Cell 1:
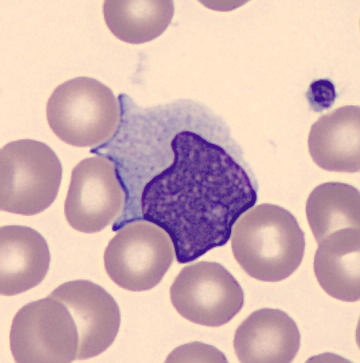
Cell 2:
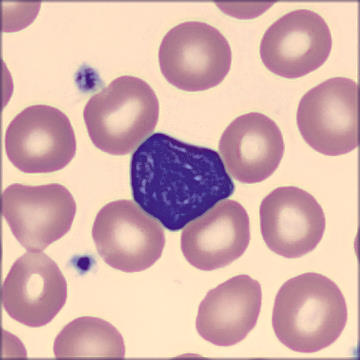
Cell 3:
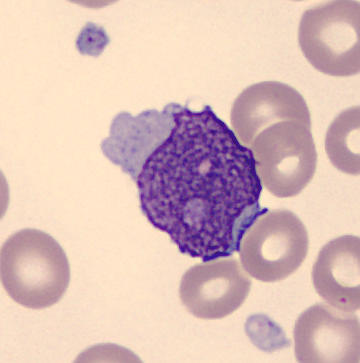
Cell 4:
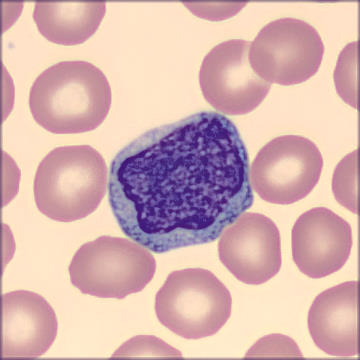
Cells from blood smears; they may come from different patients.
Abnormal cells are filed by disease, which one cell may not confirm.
Cell 1: hyperbasophilic/activated lymphocyte
Cell 2: chronic lymphocytic leukemia cell
Cell 3: myeloblast
Cell 4: chronic lymphocytic leukemia cell